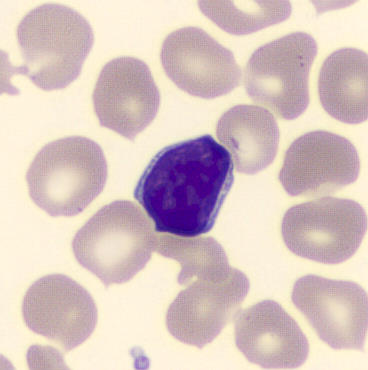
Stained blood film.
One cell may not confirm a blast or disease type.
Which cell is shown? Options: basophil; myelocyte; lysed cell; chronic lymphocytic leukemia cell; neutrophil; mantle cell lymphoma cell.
Chronic lymphocytic leukemia cell.